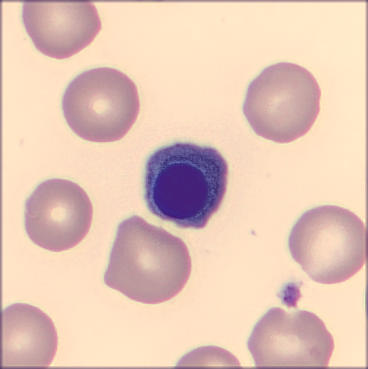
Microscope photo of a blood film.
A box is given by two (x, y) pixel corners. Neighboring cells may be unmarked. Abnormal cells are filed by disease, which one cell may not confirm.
Erythroblast: (140, 140)-(230, 229)